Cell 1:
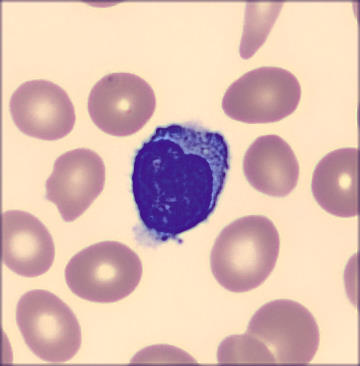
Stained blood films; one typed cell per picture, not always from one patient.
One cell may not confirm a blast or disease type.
Lymphocyte.
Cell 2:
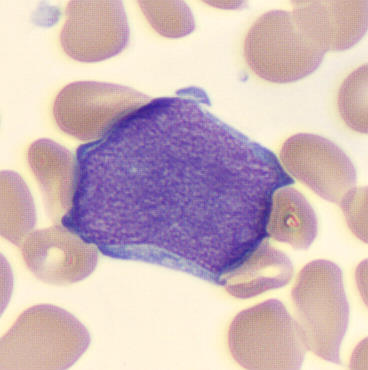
Myeloblast.
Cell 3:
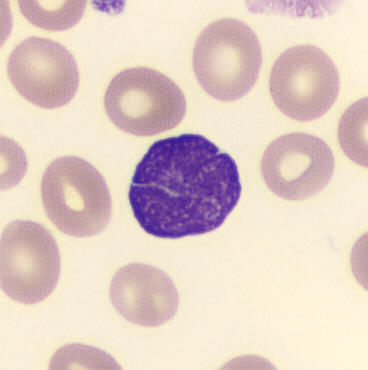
Mantle cell lymphoma cell.